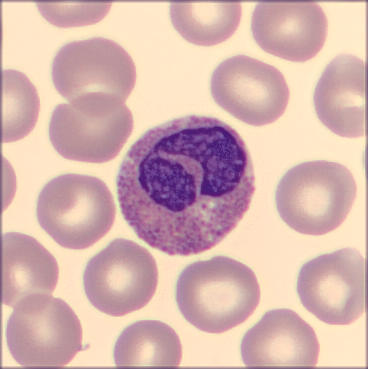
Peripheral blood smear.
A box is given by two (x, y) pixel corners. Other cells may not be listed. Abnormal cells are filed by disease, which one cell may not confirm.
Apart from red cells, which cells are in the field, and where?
Eosinophil: (114, 113)-(256, 259)